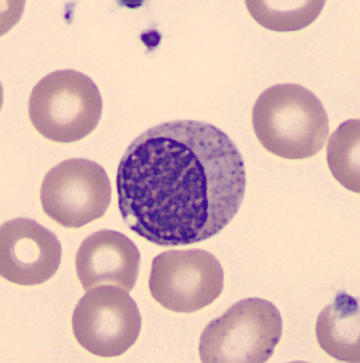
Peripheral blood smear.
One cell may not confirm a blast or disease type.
The cell is a myelocyte.